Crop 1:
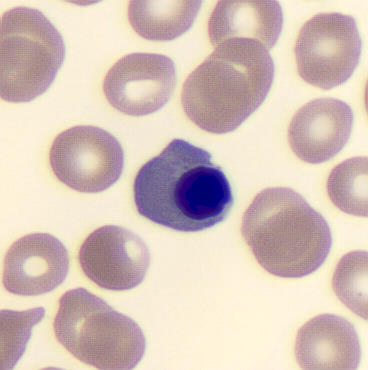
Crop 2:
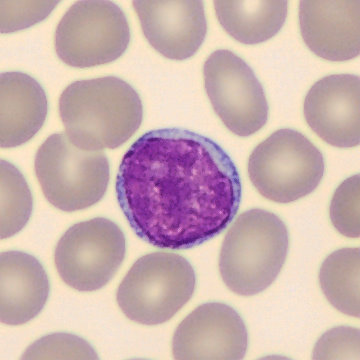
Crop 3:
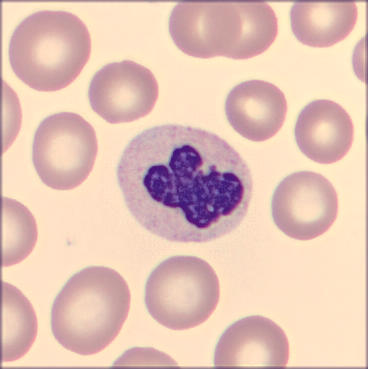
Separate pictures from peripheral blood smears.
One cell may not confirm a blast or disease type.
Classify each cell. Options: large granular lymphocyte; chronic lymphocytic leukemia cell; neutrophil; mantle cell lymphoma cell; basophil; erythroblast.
Crop 1: erythroblast
Crop 2: chronic lymphocytic leukemia cell
Crop 3: neutrophil